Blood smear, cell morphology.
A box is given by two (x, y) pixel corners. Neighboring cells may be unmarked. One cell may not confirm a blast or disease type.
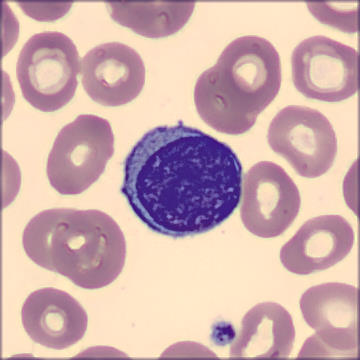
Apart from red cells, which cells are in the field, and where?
Lymphocyte: (121, 121)-(244, 239)